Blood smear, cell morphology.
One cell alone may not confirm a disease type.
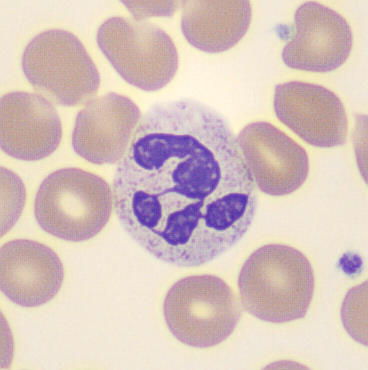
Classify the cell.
This is a neutrophil.